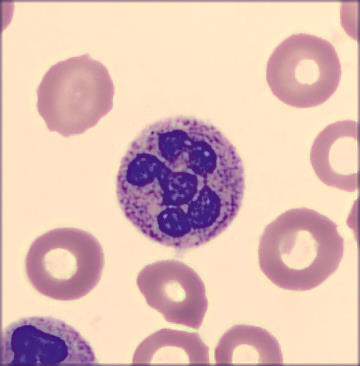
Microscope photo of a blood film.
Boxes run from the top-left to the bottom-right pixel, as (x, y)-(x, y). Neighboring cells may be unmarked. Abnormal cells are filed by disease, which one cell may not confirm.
Neutrophil: (115, 112)-(245, 252)